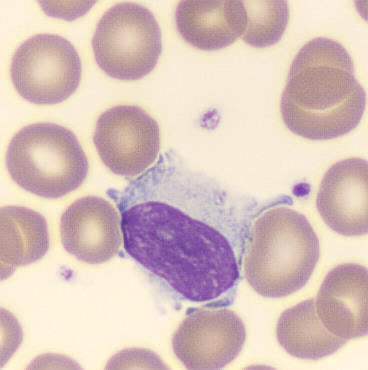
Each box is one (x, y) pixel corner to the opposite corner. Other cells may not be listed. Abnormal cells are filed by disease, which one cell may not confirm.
Peripheral blood smear.
(113, 149) to (249, 312): hyperbasophilic/activated lymphocyte